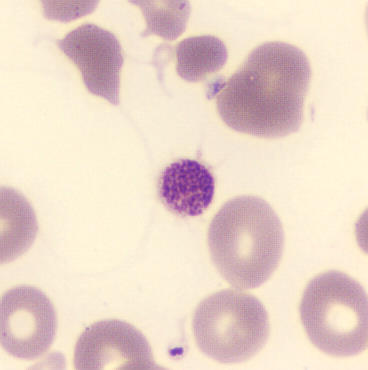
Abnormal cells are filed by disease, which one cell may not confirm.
Stained blood film.
Cell type: giant platelet.